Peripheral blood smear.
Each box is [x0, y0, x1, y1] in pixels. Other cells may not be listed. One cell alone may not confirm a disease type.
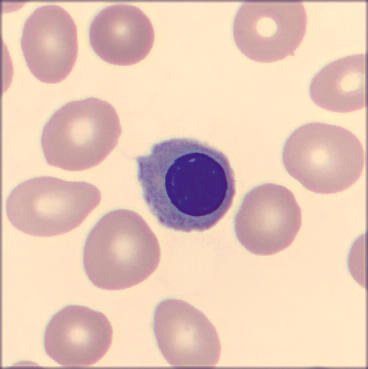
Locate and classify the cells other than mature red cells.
Erythroblast: [136, 134, 235, 232]